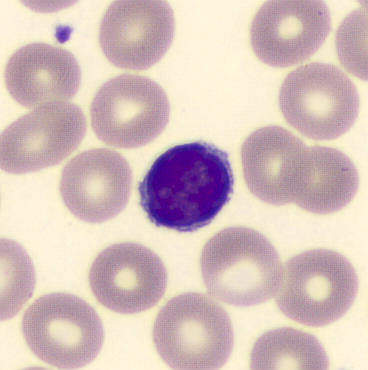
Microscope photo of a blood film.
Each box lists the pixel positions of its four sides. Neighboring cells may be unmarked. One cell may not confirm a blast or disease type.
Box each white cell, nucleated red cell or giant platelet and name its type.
Lymphocyte: left=137, top=136, right=235, bottom=233